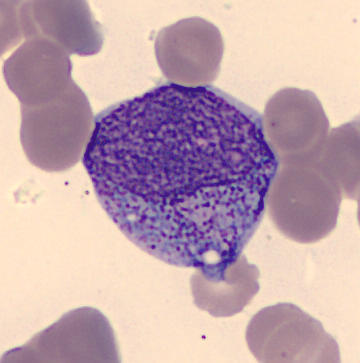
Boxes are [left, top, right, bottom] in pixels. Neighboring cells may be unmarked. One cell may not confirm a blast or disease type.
Microscope photo of a blood film.
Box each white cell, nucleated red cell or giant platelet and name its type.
Promyelocyte: [82, 79, 279, 272]